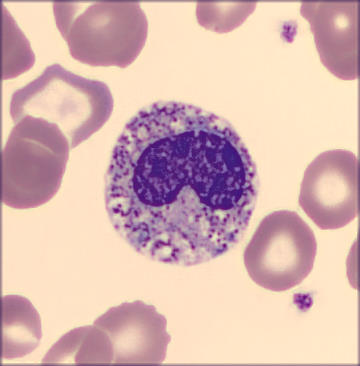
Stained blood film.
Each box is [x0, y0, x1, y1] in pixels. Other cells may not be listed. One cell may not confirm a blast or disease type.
Metamyelocyte: [101, 99, 260, 268]